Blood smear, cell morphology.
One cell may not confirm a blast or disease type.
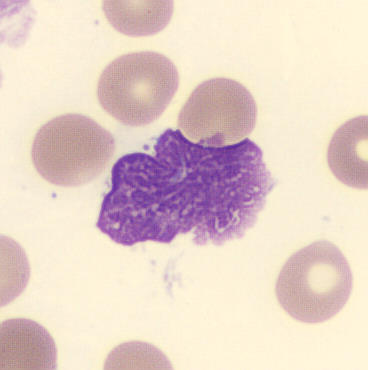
Cell type: lysed cell.